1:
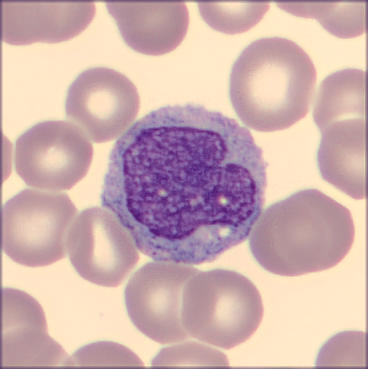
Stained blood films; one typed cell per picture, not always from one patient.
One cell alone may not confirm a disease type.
Monocyte.
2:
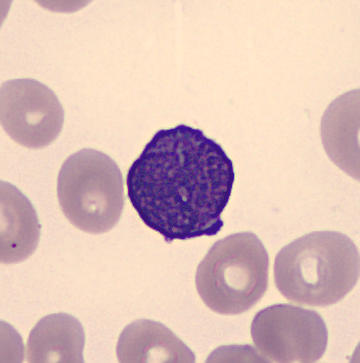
Acute promyelocytic leukemia (AML-M3) cell.